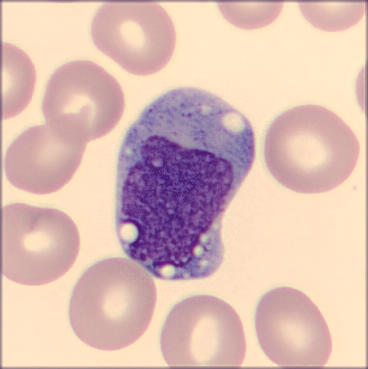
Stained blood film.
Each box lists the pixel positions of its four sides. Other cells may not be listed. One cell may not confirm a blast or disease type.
Monocyte: left=112, top=86, right=256, bottom=284